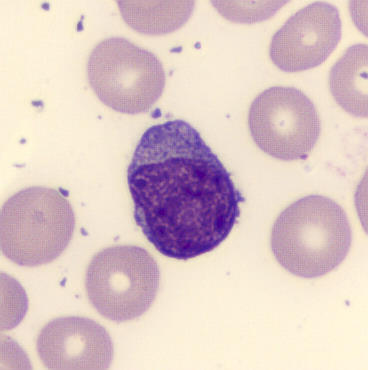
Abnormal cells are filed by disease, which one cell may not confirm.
Peripheral blood smear.
This is a lymphoblast.